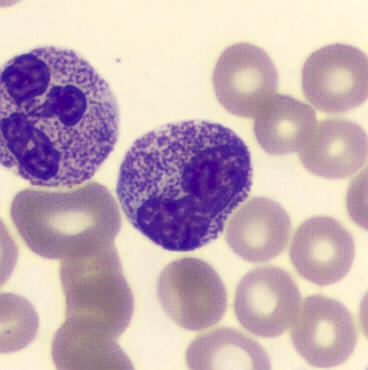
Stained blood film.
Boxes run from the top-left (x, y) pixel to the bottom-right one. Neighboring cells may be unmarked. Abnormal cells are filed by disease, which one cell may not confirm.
(0, 43) to (122, 192): neutrophil
(115, 116) to (255, 252): metamyelocyte